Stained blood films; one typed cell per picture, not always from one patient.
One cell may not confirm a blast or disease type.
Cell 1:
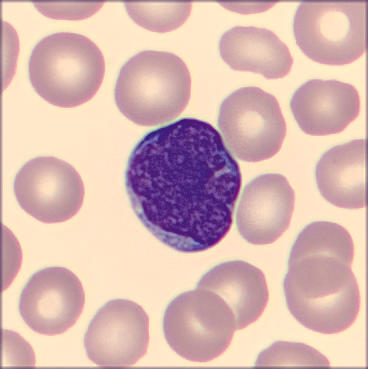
Lymphoblast.
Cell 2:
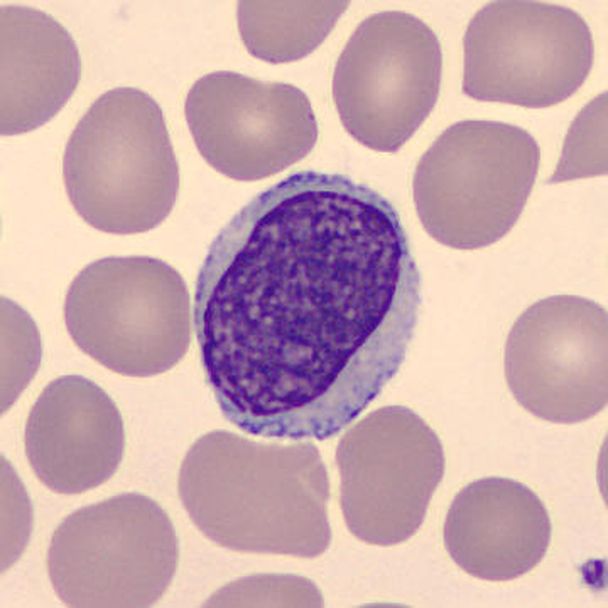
Marginal zone lymphoma cell.
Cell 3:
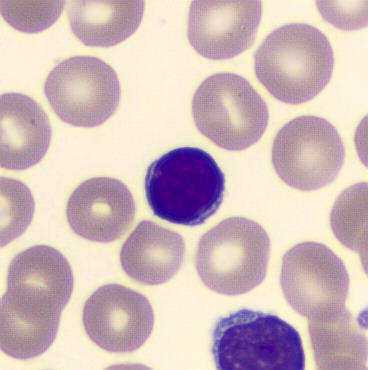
Chronic lymphocytic leukemia cell.